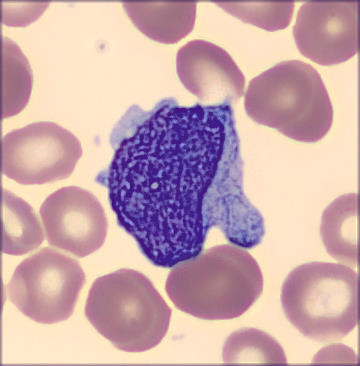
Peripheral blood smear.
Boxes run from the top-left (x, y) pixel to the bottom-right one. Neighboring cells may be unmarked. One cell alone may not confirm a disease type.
Myeloblast: (98, 96) to (248, 268)